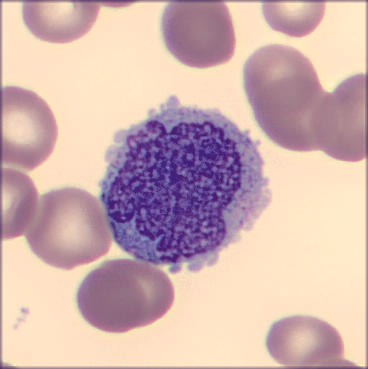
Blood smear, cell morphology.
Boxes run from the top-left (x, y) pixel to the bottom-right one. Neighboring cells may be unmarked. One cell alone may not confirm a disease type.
Monocyte: (94, 100) to (270, 274)